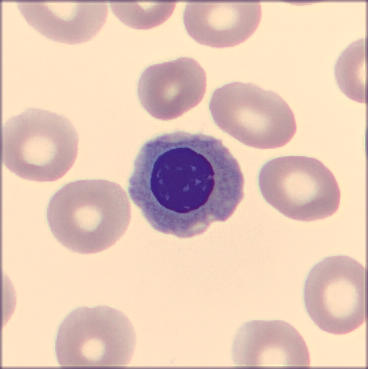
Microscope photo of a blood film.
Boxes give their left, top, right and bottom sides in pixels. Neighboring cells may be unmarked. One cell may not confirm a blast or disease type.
Erythroblast: left=128, top=129, right=243, bottom=238